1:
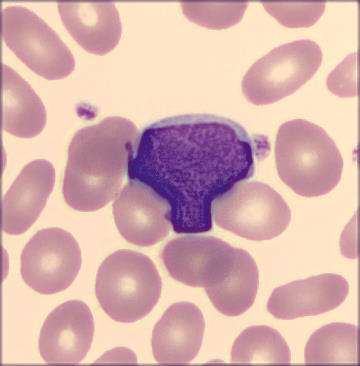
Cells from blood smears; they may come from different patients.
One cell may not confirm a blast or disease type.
Lymphoblast.
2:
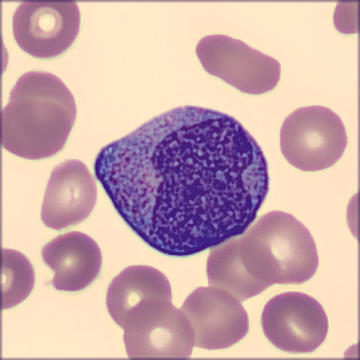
Acute promyelocytic leukemia (AML-M3) cell.
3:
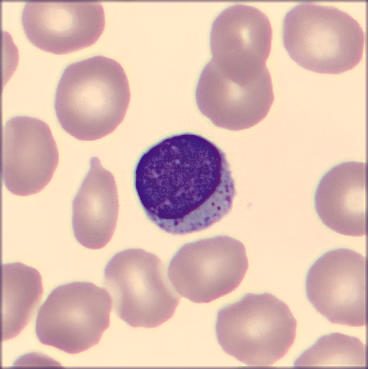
Large granular lymphocyte.
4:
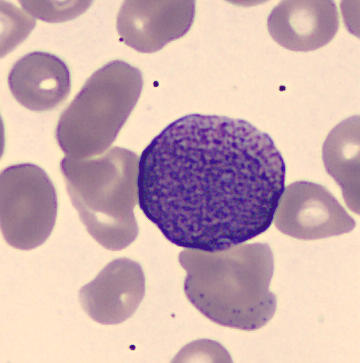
Acute promyelocytic leukemia (AML-M3) cell.